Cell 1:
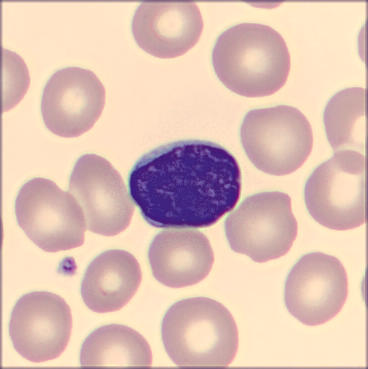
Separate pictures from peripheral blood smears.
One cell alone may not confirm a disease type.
Chronic lymphocytic leukemia cell.
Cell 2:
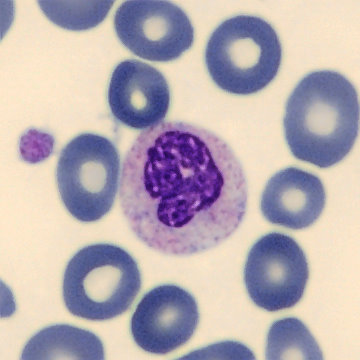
Neutrophil.